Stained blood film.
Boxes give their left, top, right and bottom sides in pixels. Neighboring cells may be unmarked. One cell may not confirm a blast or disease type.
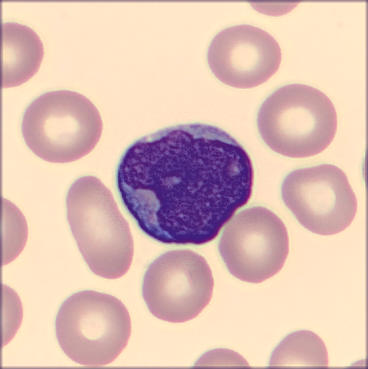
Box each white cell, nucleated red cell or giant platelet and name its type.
Lymphoblast: left=115, top=120, right=253, bottom=247